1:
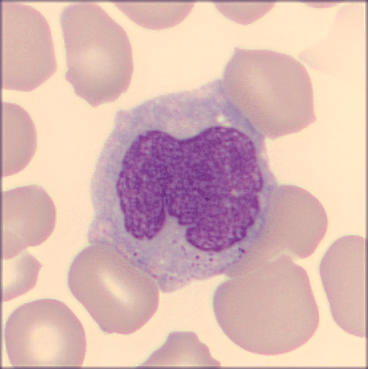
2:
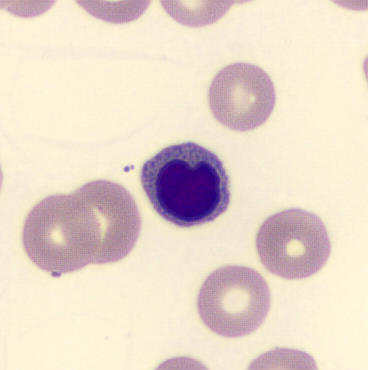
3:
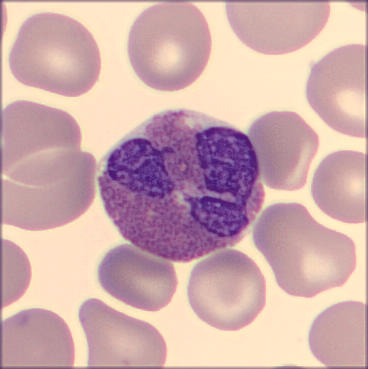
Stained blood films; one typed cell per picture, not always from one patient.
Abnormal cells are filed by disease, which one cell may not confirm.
1: monocyte
2: erythroblast
3: eosinophil